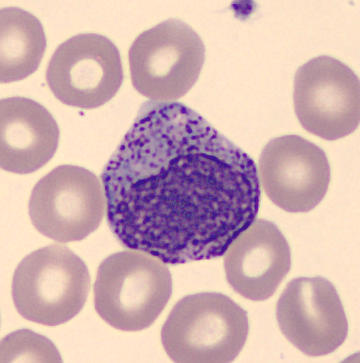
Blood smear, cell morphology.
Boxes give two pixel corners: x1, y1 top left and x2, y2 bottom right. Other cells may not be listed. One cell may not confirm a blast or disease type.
Promyelocyte: x1=99 y1=101 x2=261 y2=266